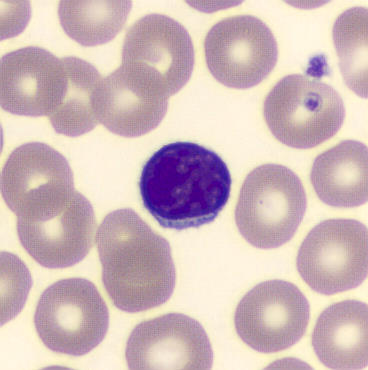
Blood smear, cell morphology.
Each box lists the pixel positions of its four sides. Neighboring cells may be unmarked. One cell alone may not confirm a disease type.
left=138, top=136, right=233, bottom=231: chronic lymphocytic leukemia cell